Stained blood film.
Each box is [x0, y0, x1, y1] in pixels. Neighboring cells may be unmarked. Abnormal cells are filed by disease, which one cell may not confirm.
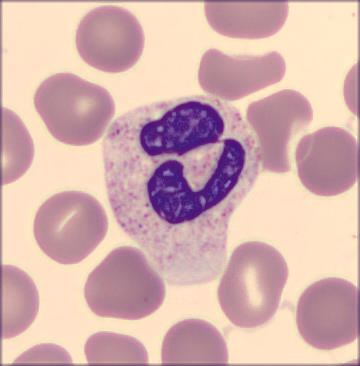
Neutrophil: [100, 96, 258, 285]